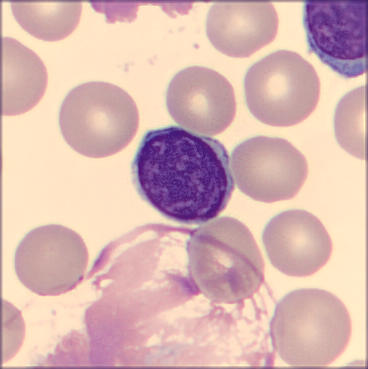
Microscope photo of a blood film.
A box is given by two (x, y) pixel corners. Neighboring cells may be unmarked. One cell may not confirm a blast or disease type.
(81, 239)-(304, 369): lysed cell
(131, 123)-(233, 225): chronic lymphocytic leukemia cell